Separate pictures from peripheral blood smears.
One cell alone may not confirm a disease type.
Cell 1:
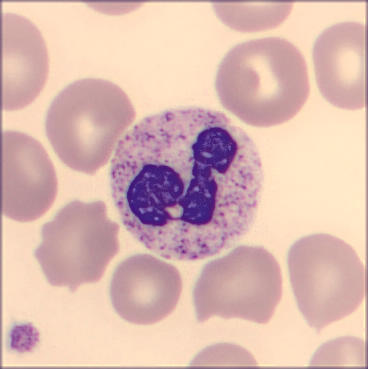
Neutrophil.
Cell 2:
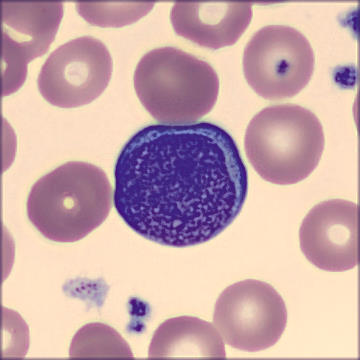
Undifferentiated blast.
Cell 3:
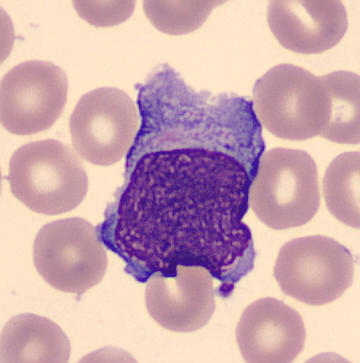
Hyperbasophilic/activated lymphocyte.
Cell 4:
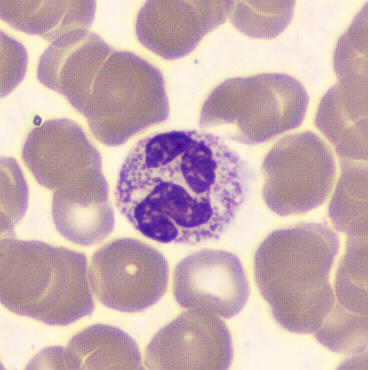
Neutrophil.
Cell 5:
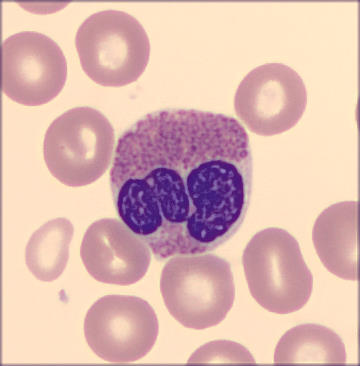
Eosinophil.
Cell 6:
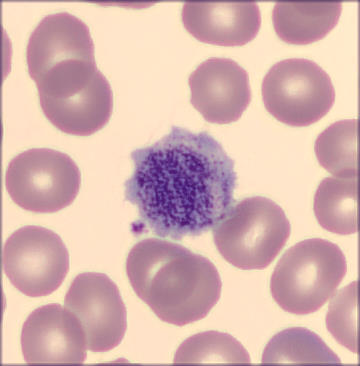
Giant platelet.
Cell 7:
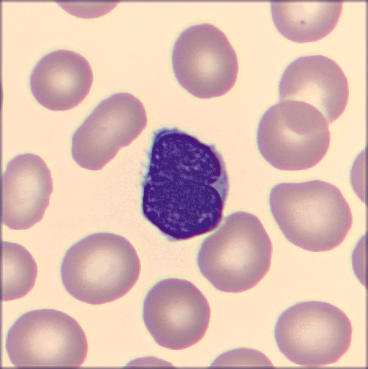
Sézary cell.
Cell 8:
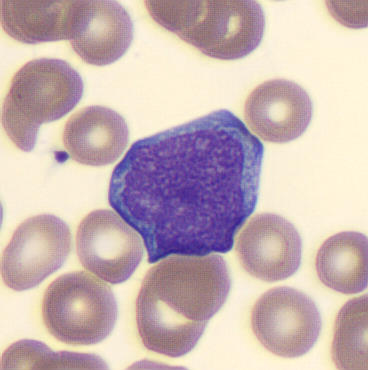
Undifferentiated blast.